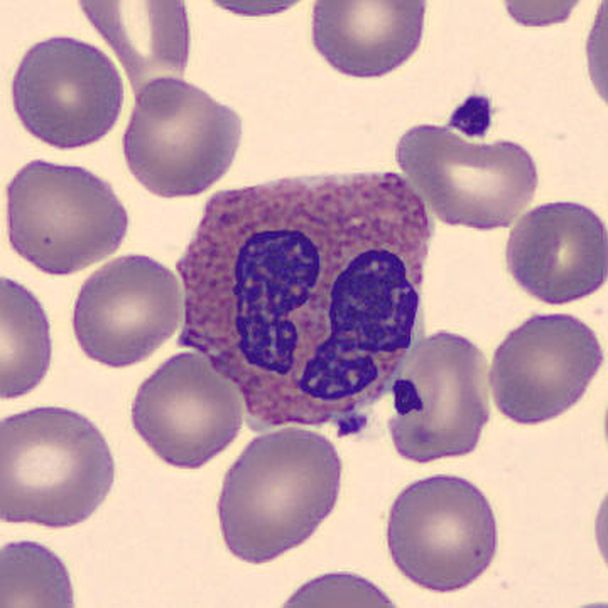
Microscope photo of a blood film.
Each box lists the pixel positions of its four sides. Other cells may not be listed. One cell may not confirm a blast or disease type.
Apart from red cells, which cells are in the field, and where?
Eosinophil: left=174, top=169, right=431, bottom=431